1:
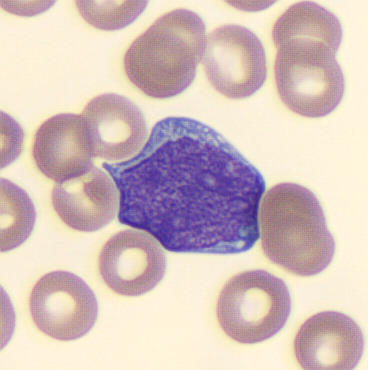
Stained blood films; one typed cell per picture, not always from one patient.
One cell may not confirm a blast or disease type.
Undifferentiated blast.
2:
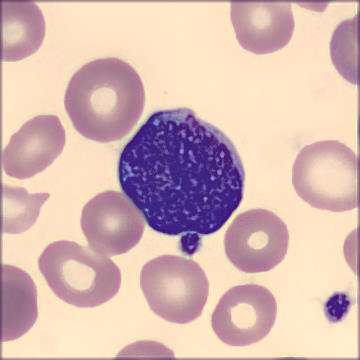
Undifferentiated blast.